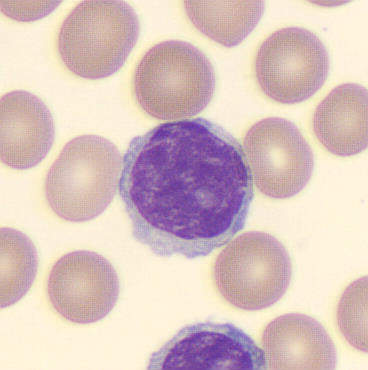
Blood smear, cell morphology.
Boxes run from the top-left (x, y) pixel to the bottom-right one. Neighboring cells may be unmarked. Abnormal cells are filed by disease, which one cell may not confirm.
Mantle cell lymphoma cell: (117, 114) to (256, 261)